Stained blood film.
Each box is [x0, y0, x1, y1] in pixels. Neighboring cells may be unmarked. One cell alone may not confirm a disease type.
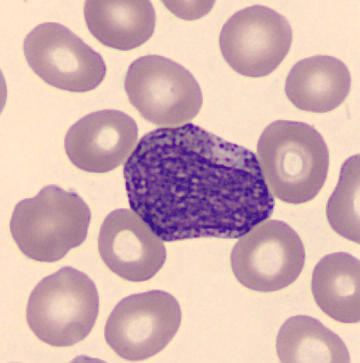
Myelocyte: [122, 120, 272, 245]